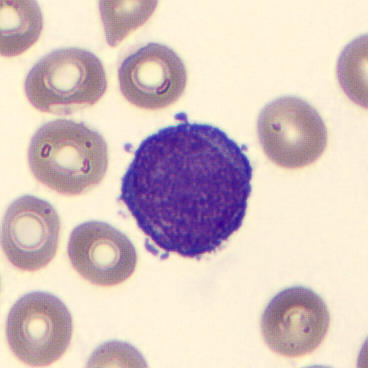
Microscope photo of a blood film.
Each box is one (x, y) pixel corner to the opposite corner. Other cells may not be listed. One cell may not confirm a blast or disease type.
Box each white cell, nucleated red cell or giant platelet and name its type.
Acute promyelocytic leukemia (AML-M3) cell: (115, 116) to (257, 262)